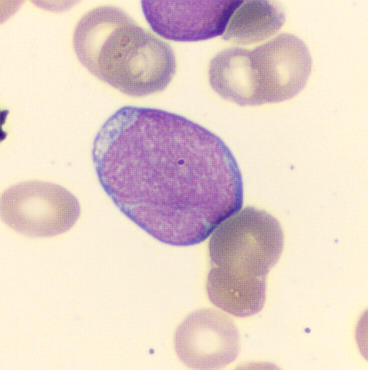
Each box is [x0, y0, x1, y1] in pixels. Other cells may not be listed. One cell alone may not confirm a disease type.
Stained blood film.
[89, 101, 245, 248]: lymphoblast